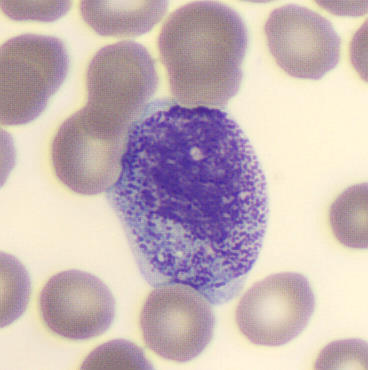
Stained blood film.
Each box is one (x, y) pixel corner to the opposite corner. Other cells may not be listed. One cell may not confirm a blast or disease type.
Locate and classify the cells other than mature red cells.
Promyelocyte: (102, 94) to (272, 304)